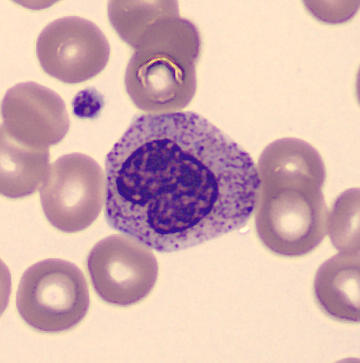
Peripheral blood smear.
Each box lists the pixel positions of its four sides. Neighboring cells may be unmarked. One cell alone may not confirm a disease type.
left=101, top=110, right=261, bottom=254: metamyelocyte